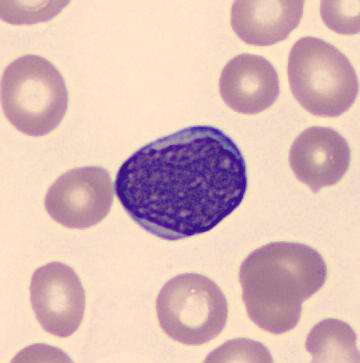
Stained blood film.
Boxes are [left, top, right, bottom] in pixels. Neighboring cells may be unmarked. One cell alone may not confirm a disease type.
Lymphoblast: [113, 122, 250, 242]